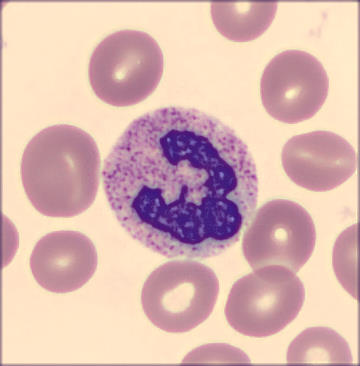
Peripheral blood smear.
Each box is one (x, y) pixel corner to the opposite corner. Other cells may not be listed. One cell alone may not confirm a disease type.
Neutrophil: (102, 103) to (258, 259)